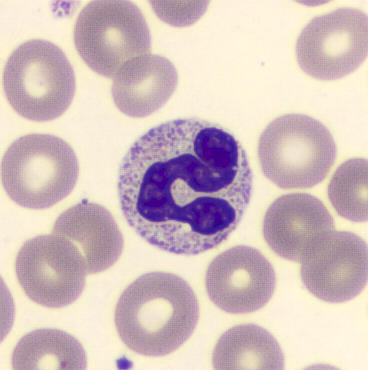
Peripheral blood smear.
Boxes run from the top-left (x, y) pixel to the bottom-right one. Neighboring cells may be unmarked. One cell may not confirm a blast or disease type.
(115, 115) to (256, 260): neutrophil